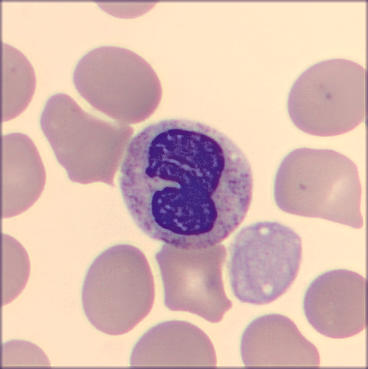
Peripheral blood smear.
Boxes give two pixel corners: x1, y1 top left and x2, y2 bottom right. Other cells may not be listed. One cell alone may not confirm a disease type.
x1=119 y1=115 x2=254 y2=251: neutrophil